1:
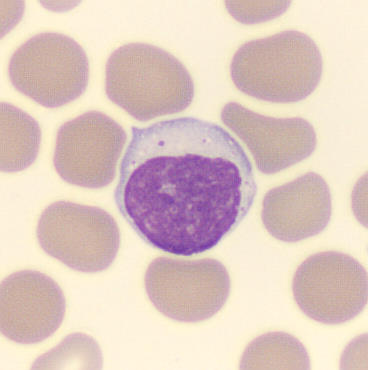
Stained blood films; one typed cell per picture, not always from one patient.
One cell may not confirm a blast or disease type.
Large granular lymphocyte.
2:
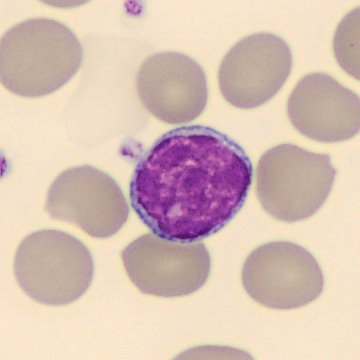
Chronic lymphocytic leukemia cell.
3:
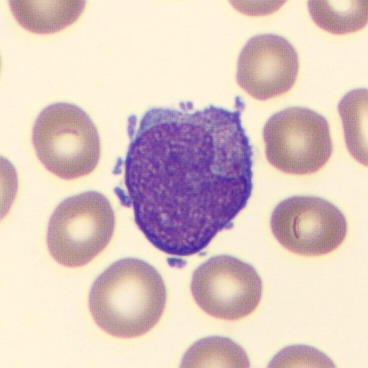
Acute promyelocytic leukemia (AML-M3) cell.
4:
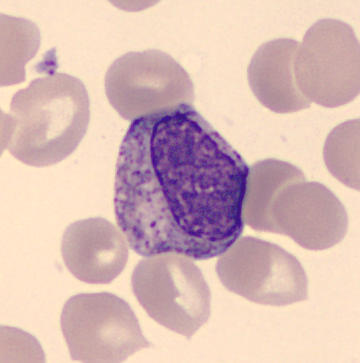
Myelocyte.
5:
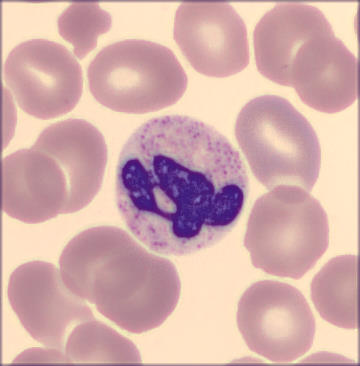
Neutrophil.
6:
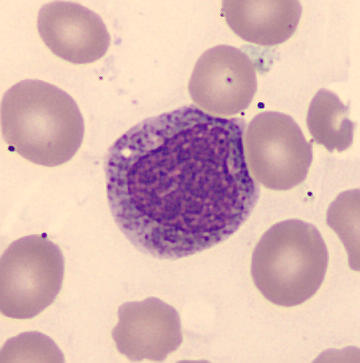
Myelocyte.